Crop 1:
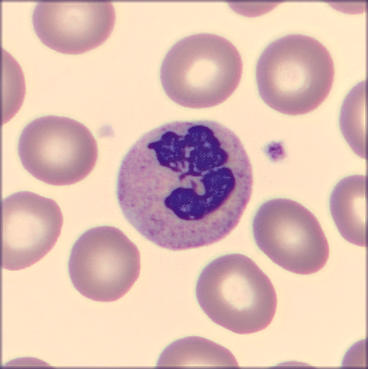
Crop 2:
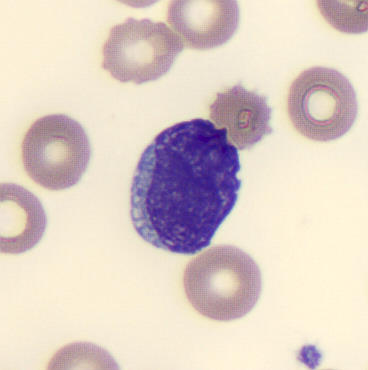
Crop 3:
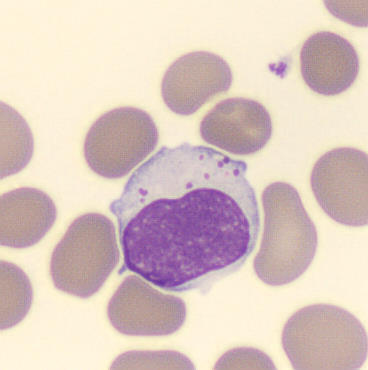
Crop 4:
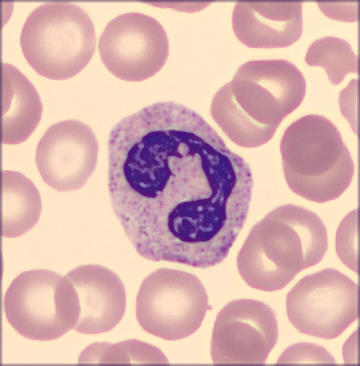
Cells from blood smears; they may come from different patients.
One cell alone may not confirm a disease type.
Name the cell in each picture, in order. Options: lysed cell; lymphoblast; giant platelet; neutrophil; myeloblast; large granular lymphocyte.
Crop 1: neutrophil
Crop 2: lymphoblast
Crop 3: large granular lymphocyte
Crop 4: neutrophil